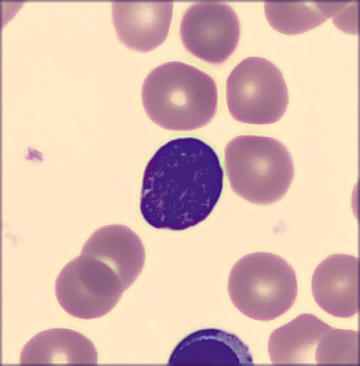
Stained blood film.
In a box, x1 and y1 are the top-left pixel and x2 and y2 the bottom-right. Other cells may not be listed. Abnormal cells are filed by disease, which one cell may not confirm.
Follicular lymphoma cell: x1=138 y1=135 x2=223 y2=231
Follicular lymphoma cell: x1=161 y1=326 x2=257 y2=366